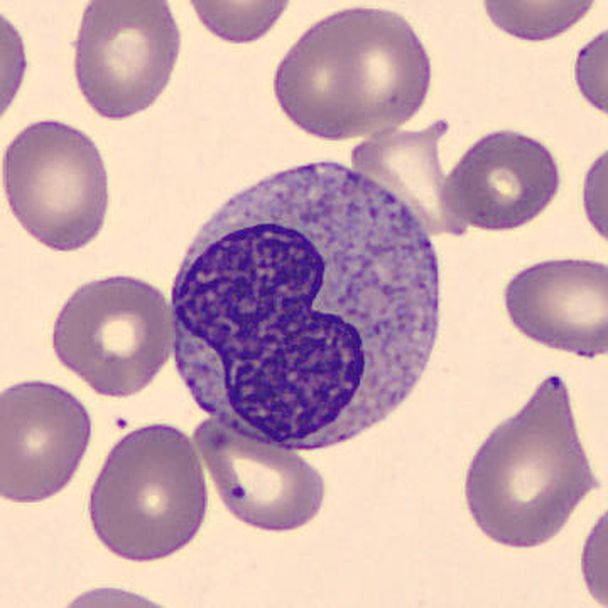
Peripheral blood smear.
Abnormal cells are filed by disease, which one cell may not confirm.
This is a metamyelocyte.